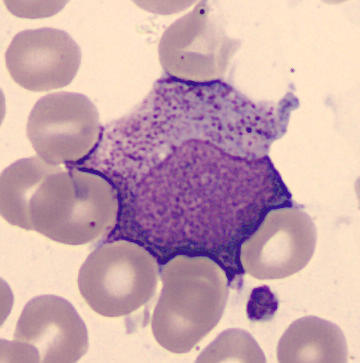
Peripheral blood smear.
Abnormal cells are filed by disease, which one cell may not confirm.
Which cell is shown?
Promyelocyte.